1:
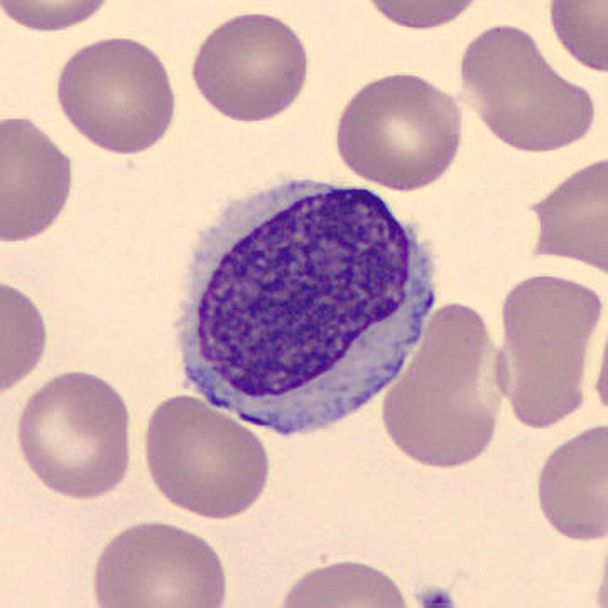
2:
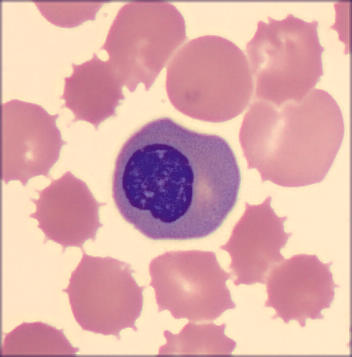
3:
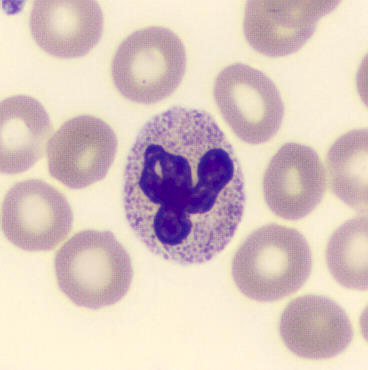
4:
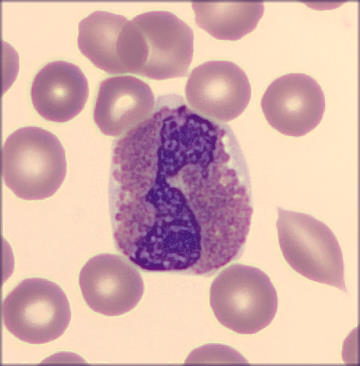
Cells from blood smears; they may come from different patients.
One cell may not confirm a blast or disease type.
1: marginal zone lymphoma cell
2: erythroblast
3: neutrophil
4: eosinophil